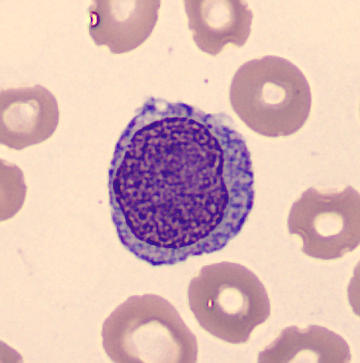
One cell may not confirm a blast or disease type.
Stained blood film.
Cell type: monoblast.